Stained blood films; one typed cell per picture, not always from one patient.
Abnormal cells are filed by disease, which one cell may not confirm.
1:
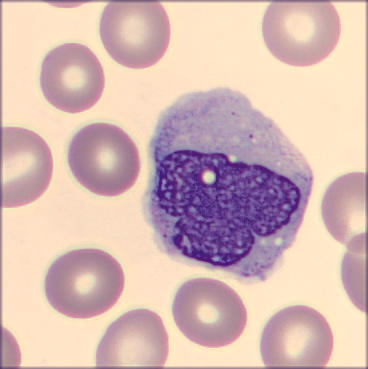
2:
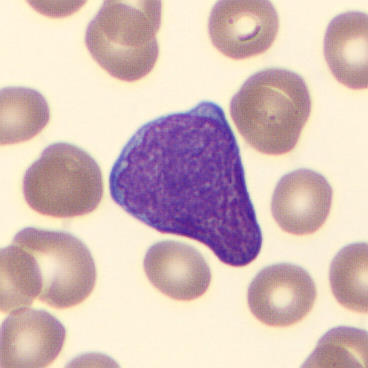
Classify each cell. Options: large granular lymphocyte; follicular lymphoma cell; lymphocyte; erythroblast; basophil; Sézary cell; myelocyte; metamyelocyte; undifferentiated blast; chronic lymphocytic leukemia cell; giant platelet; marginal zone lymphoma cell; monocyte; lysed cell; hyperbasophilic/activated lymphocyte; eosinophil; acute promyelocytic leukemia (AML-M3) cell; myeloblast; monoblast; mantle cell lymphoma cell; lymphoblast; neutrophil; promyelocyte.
1: monocyte
2: acute promyelocytic leukemia (AML-M3) cell